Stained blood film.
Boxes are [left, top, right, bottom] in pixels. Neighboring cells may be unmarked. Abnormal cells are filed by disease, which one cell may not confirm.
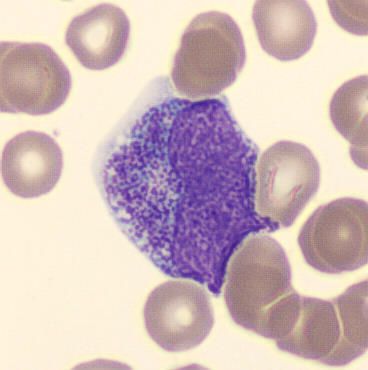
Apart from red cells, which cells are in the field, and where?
Promyelocyte: [94, 69, 264, 292]